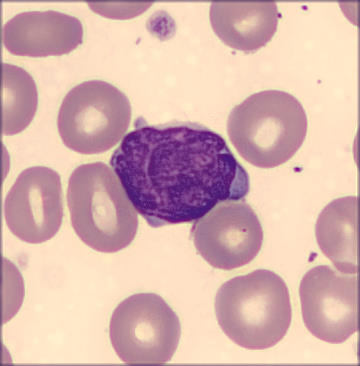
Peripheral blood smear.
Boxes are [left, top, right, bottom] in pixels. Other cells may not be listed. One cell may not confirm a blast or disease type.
Sézary cell: [110, 118, 245, 227]